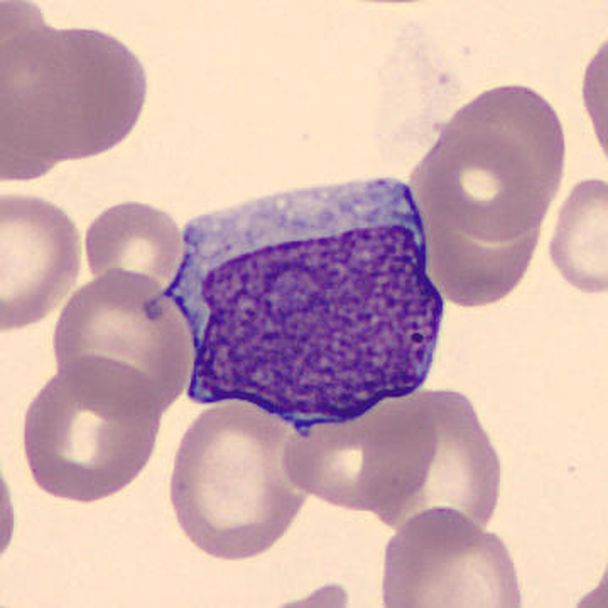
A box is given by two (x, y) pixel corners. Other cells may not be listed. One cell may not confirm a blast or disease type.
Stained blood film.
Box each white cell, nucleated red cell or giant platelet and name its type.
Myeloblast: (172, 174)-(450, 429)